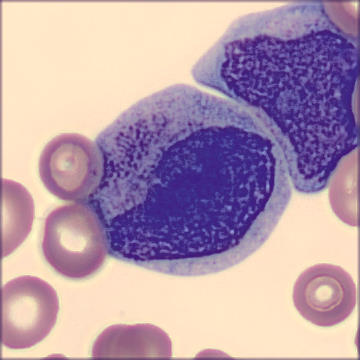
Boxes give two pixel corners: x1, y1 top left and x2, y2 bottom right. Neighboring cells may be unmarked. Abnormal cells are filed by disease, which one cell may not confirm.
Peripheral blood smear.
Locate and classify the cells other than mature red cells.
Acute promyelocytic leukemia (AML-M3) cell: x1=84 y1=86 x2=290 y2=279
Acute promyelocytic leukemia (AML-M3) cell: x1=197 y1=7 x2=356 y2=193